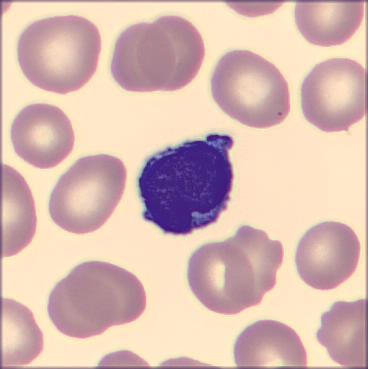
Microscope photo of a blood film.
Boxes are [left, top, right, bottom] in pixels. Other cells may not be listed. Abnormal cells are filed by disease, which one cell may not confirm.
[135, 131, 235, 237]: lymphocyte